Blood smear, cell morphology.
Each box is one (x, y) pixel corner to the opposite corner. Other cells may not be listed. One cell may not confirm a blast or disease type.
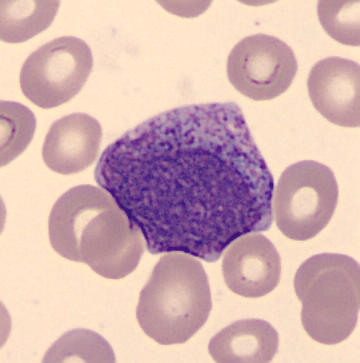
Promyelocyte: (96, 99) to (274, 263)